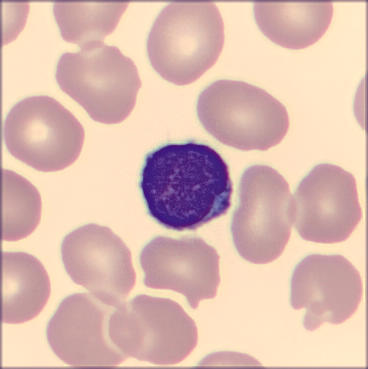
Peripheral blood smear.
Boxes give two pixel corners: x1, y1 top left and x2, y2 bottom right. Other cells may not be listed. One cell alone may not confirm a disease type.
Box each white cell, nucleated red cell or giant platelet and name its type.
Lymphocyte: x1=137 y1=136 x2=234 y2=230